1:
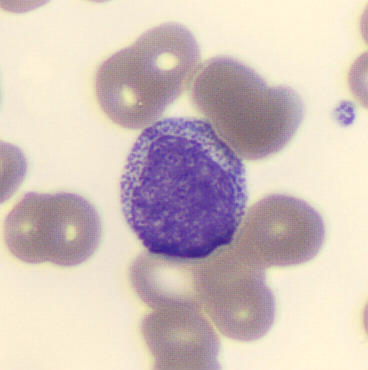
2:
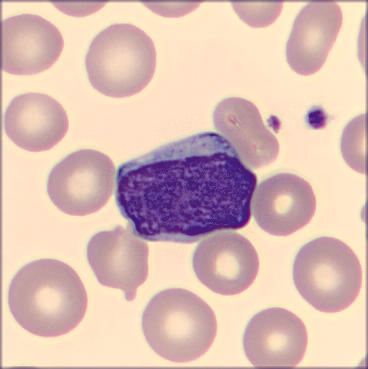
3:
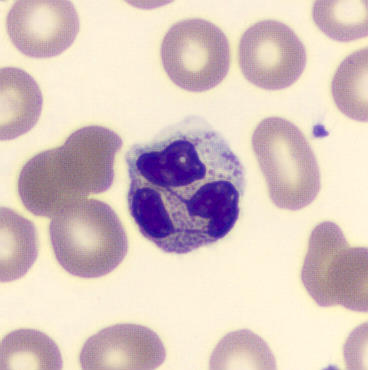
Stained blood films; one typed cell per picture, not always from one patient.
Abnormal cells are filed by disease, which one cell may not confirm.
1: myelocyte
2: chronic lymphocytic leukemia cell
3: neutrophil